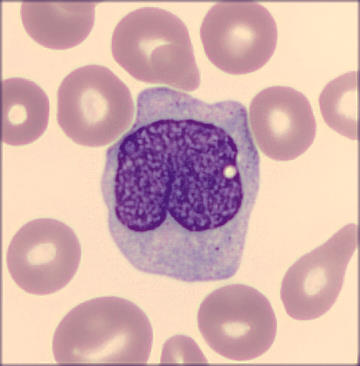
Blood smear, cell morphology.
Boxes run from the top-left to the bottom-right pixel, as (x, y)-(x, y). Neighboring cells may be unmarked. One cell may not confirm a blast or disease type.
(101, 85)-(260, 286): monocyte